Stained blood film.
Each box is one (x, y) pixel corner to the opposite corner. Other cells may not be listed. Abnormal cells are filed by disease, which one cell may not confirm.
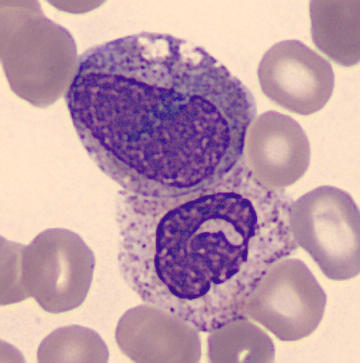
Monocyte: (62, 28) to (252, 206)